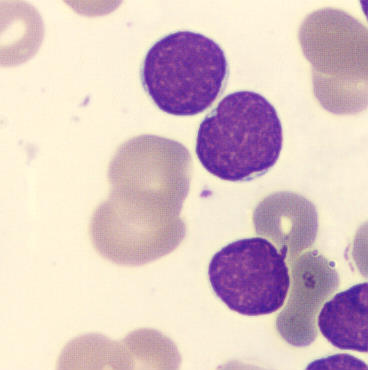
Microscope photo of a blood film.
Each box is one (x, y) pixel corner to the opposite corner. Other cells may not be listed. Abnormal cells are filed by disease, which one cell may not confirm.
Follicular lymphoma cell: (139, 27) to (229, 116)
Follicular lymphoma cell: (194, 90) to (284, 183)
Follicular lymphoma cell: (205, 234) to (290, 316)
3 cells are marked: follicular lymphoma cell (3).